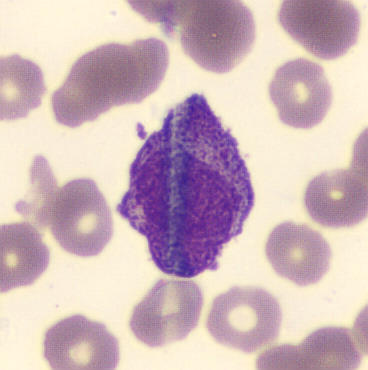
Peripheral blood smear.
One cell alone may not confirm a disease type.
Acute promyelocytic leukemia (AML-M3) cell.